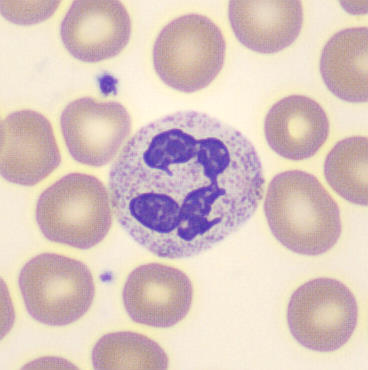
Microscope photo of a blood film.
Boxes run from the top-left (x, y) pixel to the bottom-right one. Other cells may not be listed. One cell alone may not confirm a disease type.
Neutrophil: (107, 105) to (266, 260)